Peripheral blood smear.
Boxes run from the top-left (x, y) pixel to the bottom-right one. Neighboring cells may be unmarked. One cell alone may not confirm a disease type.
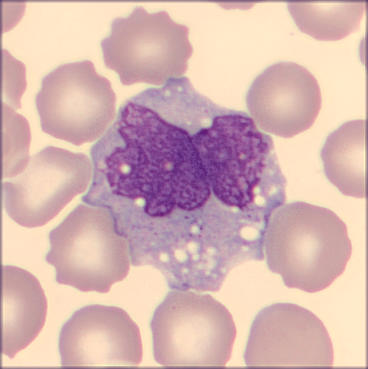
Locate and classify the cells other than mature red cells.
Monocyte: (87, 74) to (285, 295)